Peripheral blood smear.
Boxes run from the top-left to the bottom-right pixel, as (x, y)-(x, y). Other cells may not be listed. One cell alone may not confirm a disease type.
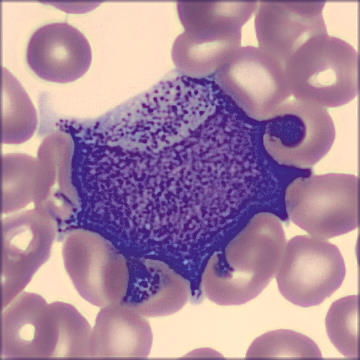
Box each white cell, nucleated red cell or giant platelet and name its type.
Promyelocyte: (50, 66)-(328, 312)